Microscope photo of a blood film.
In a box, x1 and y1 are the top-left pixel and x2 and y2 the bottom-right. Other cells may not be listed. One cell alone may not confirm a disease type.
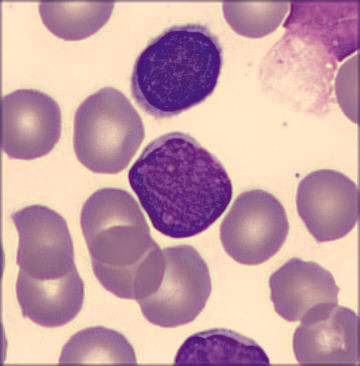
Follicular lymphoma cell: x1=128 y1=132 x2=232 y2=238
Follicular lymphoma cell: x1=129 y1=22 x2=223 y2=117